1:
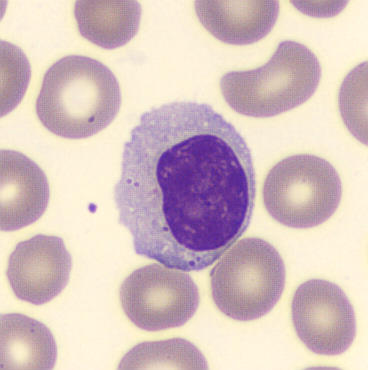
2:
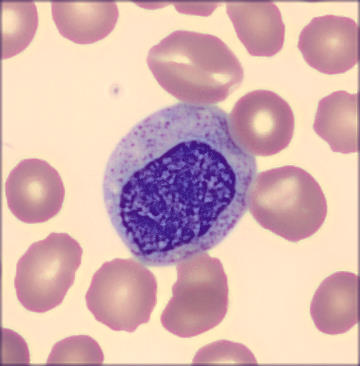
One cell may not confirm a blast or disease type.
Stained blood films; one typed cell per picture, not always from one patient.
1: large granular lymphocyte
2: myelocyte